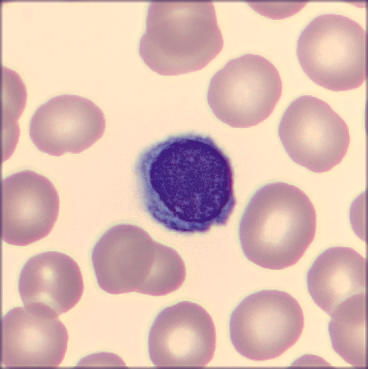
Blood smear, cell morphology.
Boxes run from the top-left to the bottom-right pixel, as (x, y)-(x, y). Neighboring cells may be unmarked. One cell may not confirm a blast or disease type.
Lymphocyte: (134, 130)-(235, 235)